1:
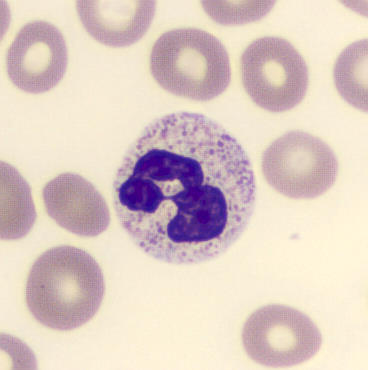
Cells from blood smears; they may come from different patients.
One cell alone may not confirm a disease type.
Neutrophil.
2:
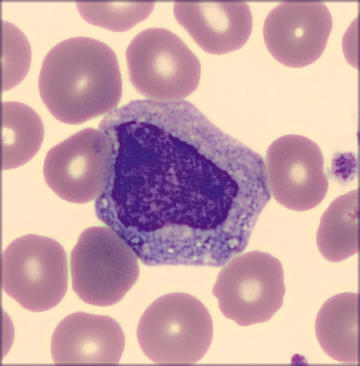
Myelocyte.